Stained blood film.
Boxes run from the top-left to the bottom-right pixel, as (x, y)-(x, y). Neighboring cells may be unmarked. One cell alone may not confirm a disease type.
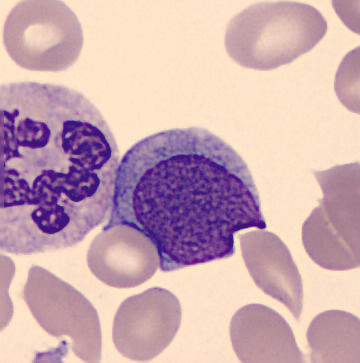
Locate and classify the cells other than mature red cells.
Neutrophil: (0, 71)-(108, 246)
Myeloblast: (112, 124)-(266, 272)